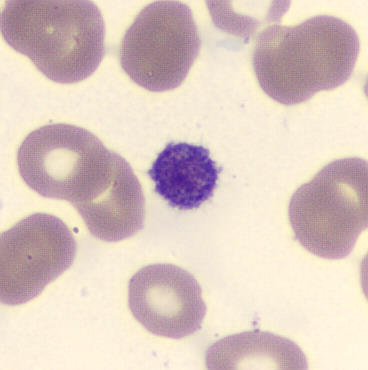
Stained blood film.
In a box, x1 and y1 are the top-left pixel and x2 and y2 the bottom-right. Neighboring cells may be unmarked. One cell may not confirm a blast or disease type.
x1=148 y1=139 x2=225 y2=211: giant platelet